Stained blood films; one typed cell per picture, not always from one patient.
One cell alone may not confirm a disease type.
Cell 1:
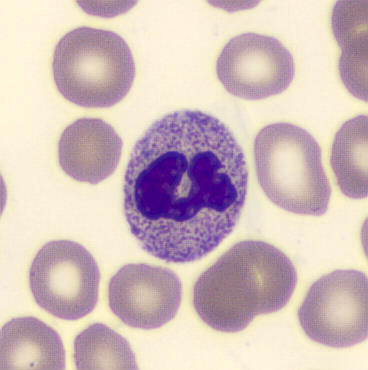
Neutrophil.
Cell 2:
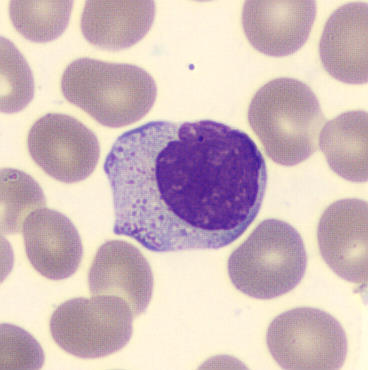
Large granular lymphocyte.
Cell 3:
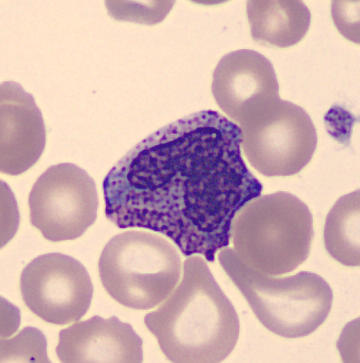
Metamyelocyte.
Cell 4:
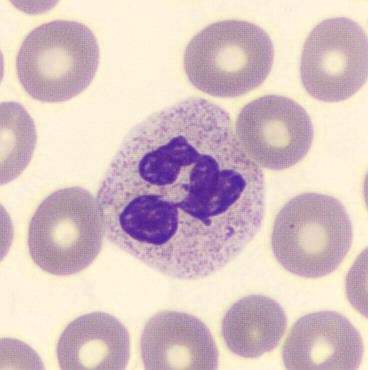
Neutrophil.